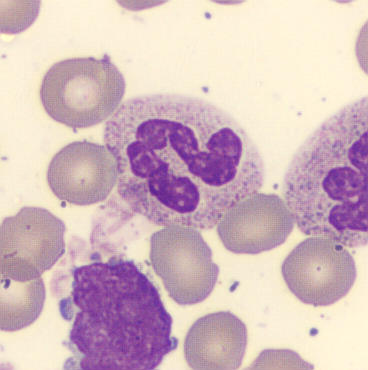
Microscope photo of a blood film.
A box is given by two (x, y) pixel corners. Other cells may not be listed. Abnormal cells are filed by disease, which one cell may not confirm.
Neutrophil: (101, 89)-(263, 232)